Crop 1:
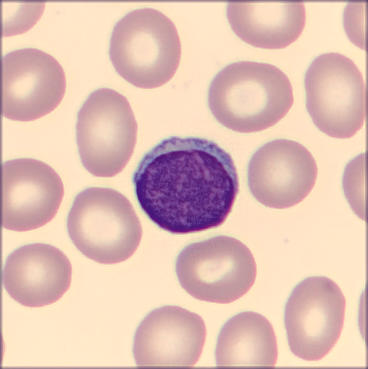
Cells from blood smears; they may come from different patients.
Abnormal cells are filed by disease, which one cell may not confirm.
Lymphocyte.
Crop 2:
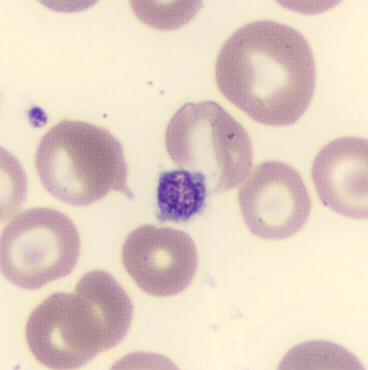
Giant platelet.